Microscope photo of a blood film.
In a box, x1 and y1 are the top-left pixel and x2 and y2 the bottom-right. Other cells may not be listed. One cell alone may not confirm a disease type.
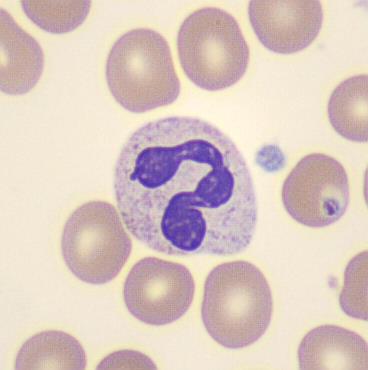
Neutrophil: x1=112 y1=114 x2=259 y2=260